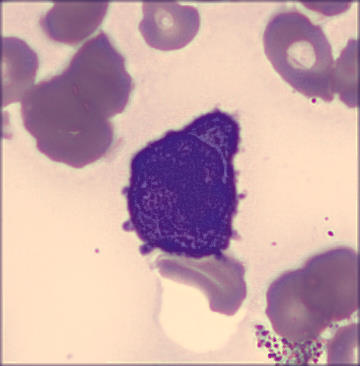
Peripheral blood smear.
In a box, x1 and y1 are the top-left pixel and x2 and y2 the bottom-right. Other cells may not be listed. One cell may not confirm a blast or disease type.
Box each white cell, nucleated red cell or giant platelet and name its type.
Acute promyelocytic leukemia (AML-M3) cell: x1=122 y1=109 x2=244 y2=266